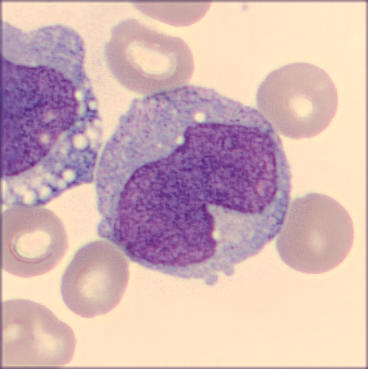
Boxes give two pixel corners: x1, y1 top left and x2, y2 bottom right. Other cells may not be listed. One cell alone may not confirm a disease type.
Peripheral blood smear.
x1=1 y1=29 x2=91 y2=210: monoblast
x1=93 y1=81 x2=291 y2=285: monoblast